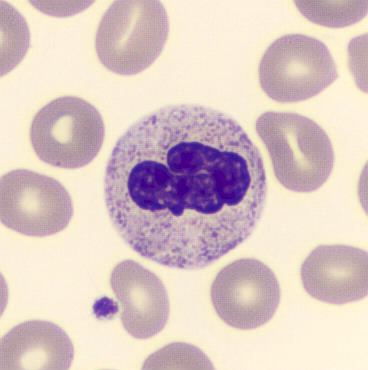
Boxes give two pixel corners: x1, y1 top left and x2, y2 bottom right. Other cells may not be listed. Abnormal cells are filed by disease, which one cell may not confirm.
Microscope photo of a blood film.
x1=102 y1=102 x2=270 y2=272: neutrophil